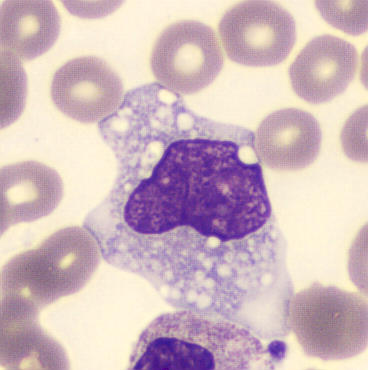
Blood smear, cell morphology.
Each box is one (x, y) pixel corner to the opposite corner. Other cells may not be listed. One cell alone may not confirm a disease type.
(85, 79) to (284, 342): monocyte